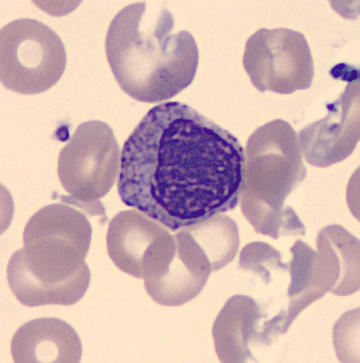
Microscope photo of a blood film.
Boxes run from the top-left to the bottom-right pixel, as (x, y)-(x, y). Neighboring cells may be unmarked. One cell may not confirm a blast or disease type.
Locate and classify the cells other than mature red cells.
Myelocyte: (117, 98)-(244, 232)